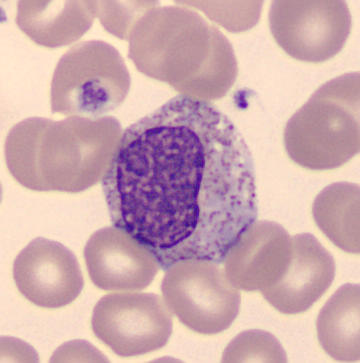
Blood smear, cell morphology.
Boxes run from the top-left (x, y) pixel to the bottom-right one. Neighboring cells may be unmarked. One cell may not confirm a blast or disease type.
Myelocyte: (99, 95) to (257, 273)